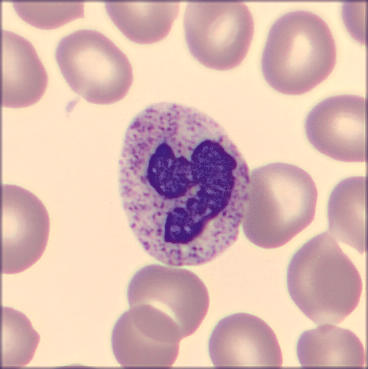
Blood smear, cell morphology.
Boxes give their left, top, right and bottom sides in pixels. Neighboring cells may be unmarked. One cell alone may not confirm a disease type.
Neutrophil: left=116, top=98, right=249, bottom=270